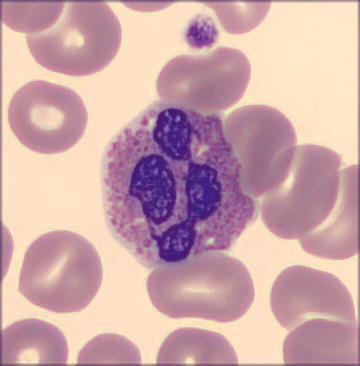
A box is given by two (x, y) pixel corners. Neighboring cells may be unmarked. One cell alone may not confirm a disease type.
Peripheral blood smear.
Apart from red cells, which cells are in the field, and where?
Eosinophil: (97, 99)-(254, 270)